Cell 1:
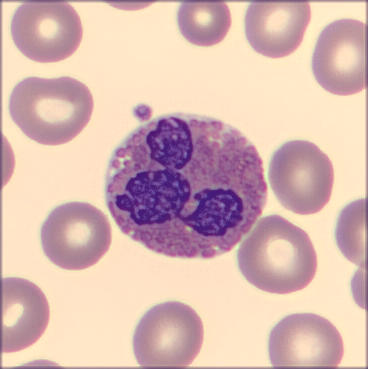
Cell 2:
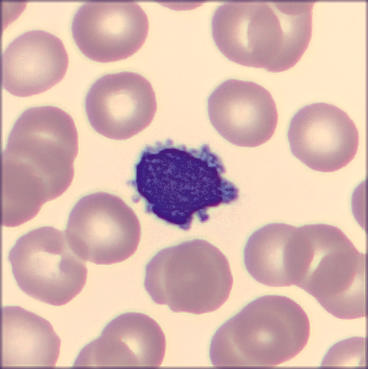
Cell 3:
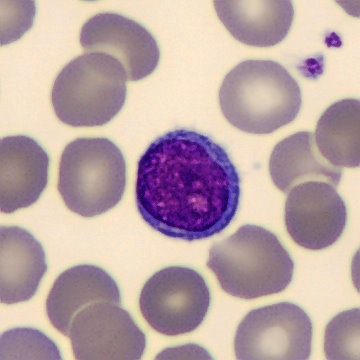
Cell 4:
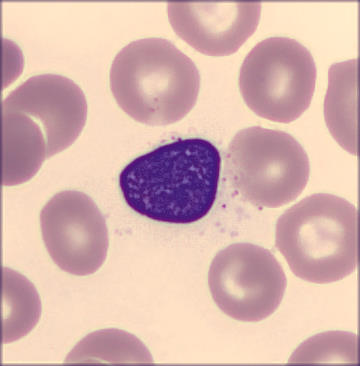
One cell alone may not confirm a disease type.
Cells from blood smears; they may come from different patients.
Cell 1: eosinophil
Cell 2: lymphocyte
Cell 3: lymphocyte
Cell 4: lysed cell